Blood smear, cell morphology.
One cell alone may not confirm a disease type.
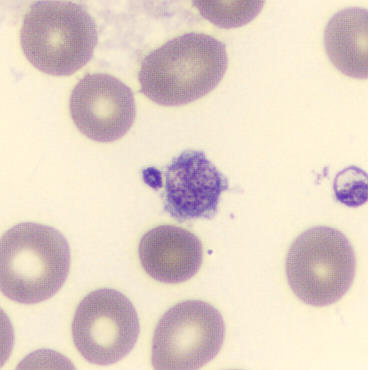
Classified as a giant platelet.